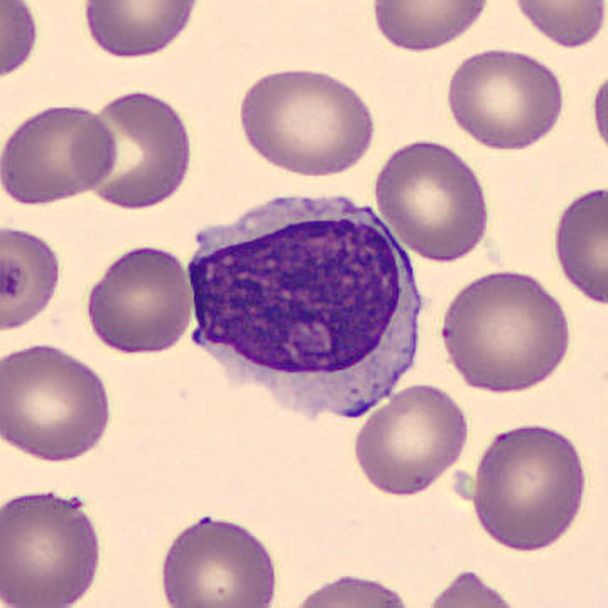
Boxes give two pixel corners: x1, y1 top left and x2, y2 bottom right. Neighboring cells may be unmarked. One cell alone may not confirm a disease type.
Stained blood film.
x1=184 y1=191 x2=424 y2=426: marginal zone lymphoma cell